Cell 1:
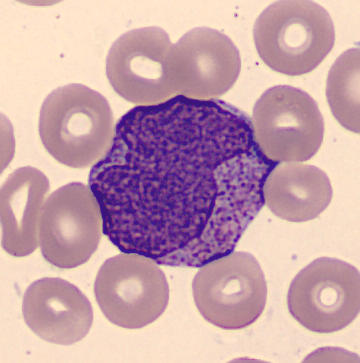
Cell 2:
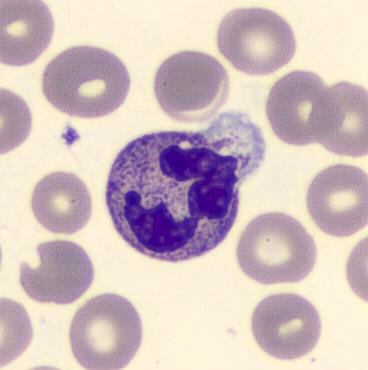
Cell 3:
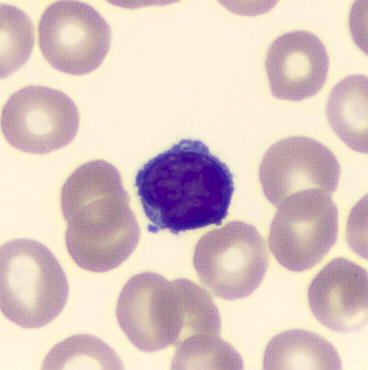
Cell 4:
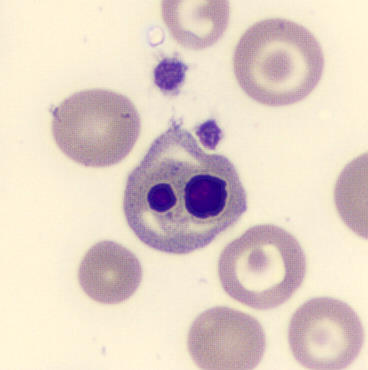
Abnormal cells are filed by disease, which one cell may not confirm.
Separate pictures from peripheral blood smears.
Cell 1: promyelocyte
Cell 2: neutrophil
Cell 3: marginal zone lymphoma cell
Cell 4: erythroblast